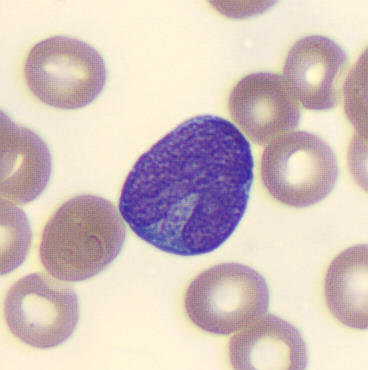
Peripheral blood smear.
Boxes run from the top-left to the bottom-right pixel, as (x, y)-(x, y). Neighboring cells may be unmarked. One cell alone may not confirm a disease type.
(115, 110)-(259, 260): myeloblast